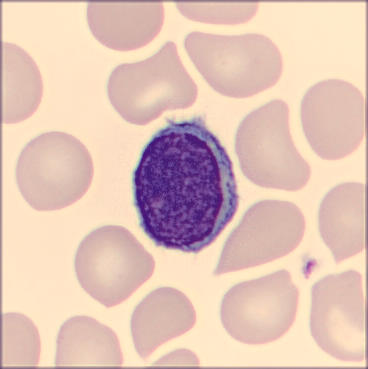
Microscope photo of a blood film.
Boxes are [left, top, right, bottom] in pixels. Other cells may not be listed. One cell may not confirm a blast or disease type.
Lymphocyte: [129, 117, 240, 254]